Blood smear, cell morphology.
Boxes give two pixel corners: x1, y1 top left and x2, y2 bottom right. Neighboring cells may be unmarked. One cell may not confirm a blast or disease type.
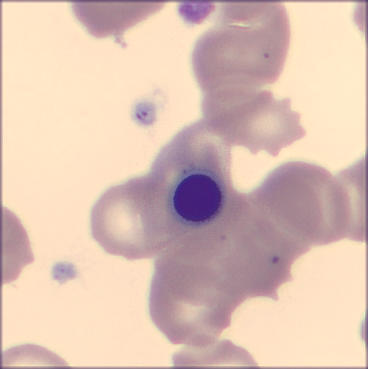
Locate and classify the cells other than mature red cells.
Erythroblast: x1=144 y1=127 x2=239 y2=256